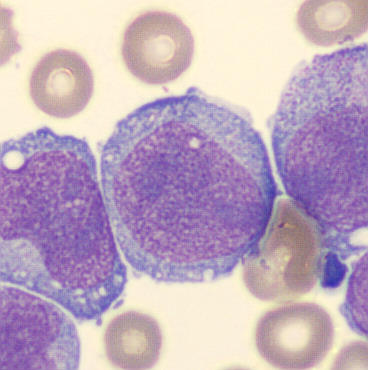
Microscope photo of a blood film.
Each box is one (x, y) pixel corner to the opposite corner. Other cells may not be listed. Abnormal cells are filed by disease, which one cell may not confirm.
Monoblast: (0, 109) to (96, 307)
Monoblast: (97, 85) to (279, 289)
Monoblast: (282, 29) to (368, 205)
3 cells are marked: monoblast (3).